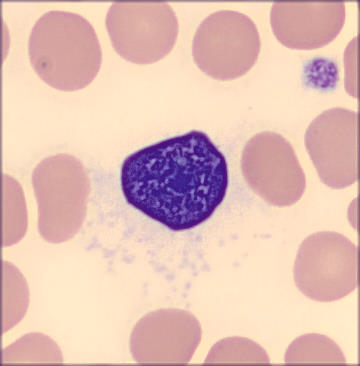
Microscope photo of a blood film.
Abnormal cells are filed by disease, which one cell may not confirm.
Classified as a lysed cell.